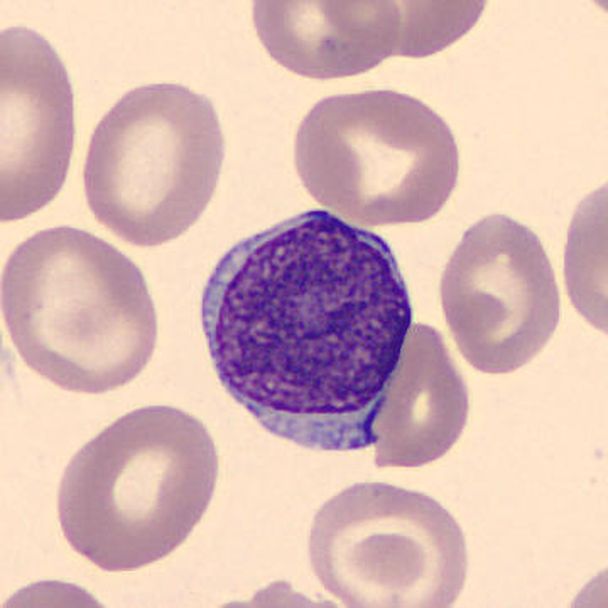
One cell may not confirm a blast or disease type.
Blood smear, cell morphology.
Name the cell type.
Undifferentiated blast.